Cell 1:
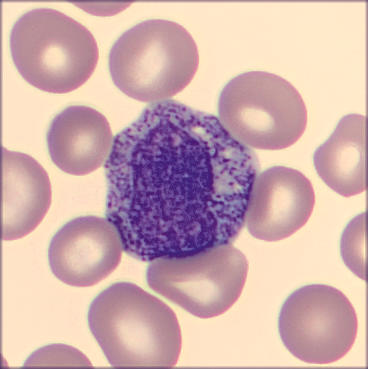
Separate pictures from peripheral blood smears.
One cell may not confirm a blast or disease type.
Myelocyte.
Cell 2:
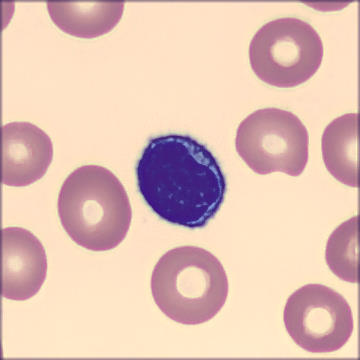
Chronic lymphocytic leukemia cell.
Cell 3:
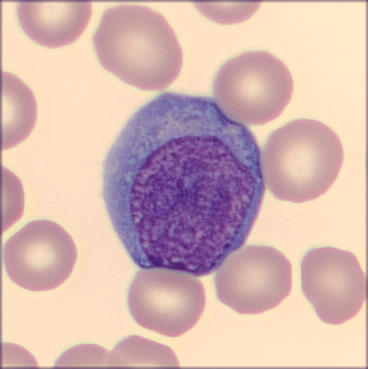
Hyperbasophilic/activated lymphocyte.